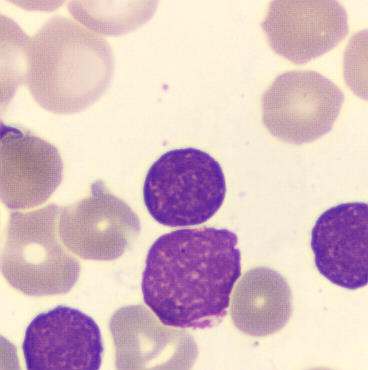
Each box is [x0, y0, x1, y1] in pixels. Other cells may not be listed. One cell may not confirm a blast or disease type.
Microscope photo of a blood film.
[129, 236, 260, 325]: lysed cell
[141, 144, 228, 228]: follicular lymphoma cell